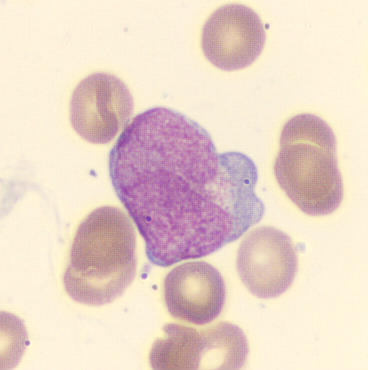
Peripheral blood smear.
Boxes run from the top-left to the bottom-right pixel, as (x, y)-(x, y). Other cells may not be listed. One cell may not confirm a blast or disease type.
Acute promyelocytic leukemia (AML-M3) cell: (106, 106)-(264, 268)